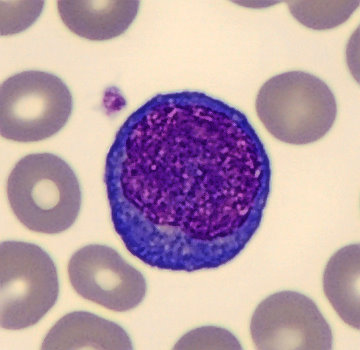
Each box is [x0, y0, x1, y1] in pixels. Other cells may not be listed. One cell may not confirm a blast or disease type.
Blood smear, cell morphology.
[102, 88, 273, 273]: hyperbasophilic/activated lymphocyte